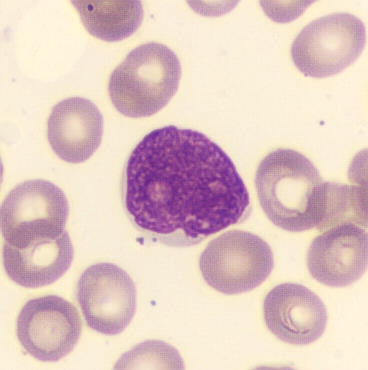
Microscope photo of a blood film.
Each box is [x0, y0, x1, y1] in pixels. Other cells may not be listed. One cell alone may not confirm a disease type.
[117, 122, 252, 250]: lymphoblast